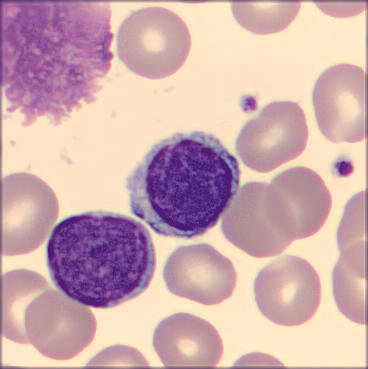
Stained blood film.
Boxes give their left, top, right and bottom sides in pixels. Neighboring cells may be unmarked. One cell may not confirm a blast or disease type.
left=4, top=7, right=125, bottom=104: lysed cell
left=45, top=208, right=155, bottom=310: chronic lymphocytic leukemia cell
left=126, top=128, right=241, bottom=240: chronic lymphocytic leukemia cell
3 cells are marked: chronic lymphocytic leukemia cell (2) and lysed cell (1).